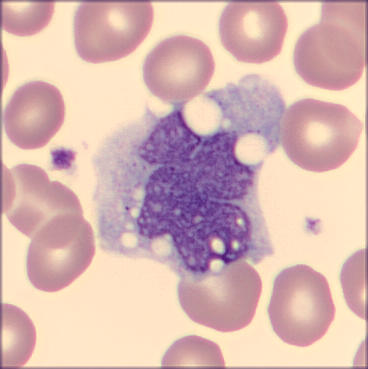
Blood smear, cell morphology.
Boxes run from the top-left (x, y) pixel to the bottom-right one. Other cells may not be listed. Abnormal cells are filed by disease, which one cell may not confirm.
(92, 83) to (281, 291): monocyte